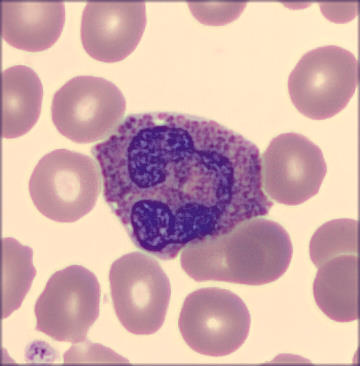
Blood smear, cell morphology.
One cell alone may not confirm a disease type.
Cell type: eosinophil.